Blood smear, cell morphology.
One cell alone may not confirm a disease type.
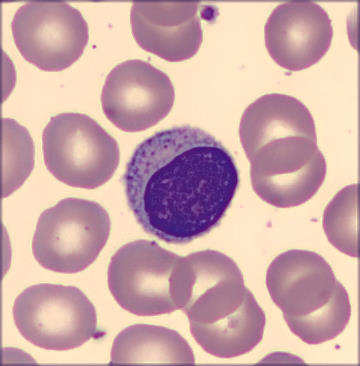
Large granular lymphocyte.